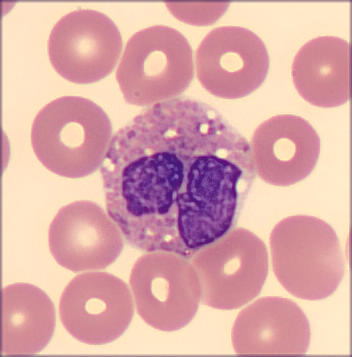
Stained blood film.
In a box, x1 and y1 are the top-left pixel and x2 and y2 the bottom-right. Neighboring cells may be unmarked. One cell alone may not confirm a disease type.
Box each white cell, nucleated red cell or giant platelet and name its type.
Eosinophil: x1=100 y1=96 x2=257 y2=260